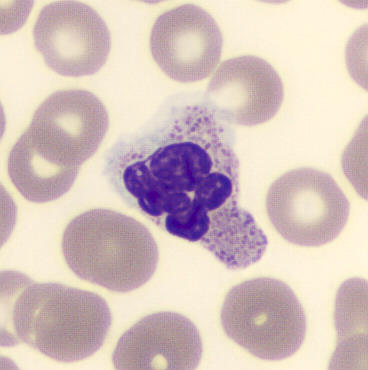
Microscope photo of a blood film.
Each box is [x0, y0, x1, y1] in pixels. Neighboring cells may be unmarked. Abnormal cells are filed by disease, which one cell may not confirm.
Neutrophil: [104, 101, 254, 260]